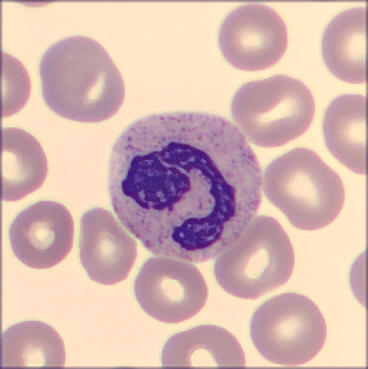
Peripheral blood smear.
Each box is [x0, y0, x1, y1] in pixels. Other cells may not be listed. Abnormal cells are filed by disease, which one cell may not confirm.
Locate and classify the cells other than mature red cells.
Neutrophil: [106, 110, 261, 264]